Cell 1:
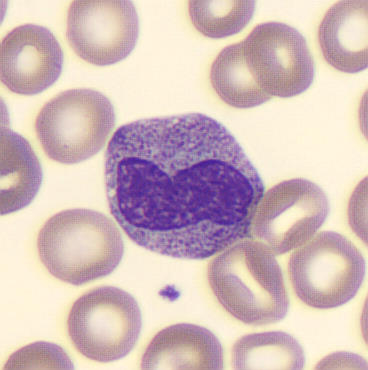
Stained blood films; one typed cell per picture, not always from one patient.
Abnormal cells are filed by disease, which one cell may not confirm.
Metamyelocyte.
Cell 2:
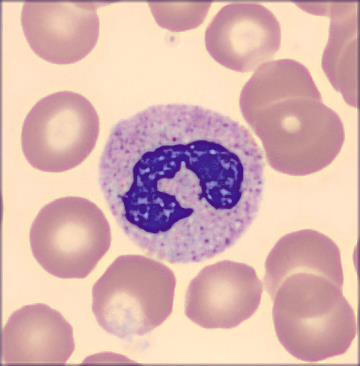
Neutrophil.